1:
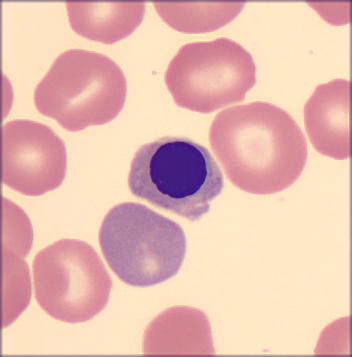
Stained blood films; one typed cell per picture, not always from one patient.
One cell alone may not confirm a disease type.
Erythroblast.
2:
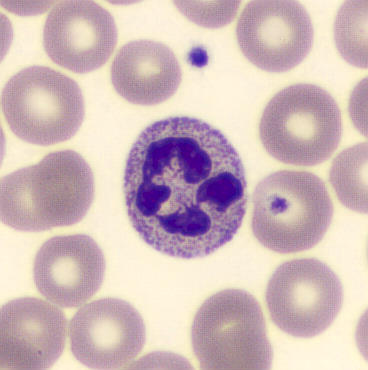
Neutrophil.
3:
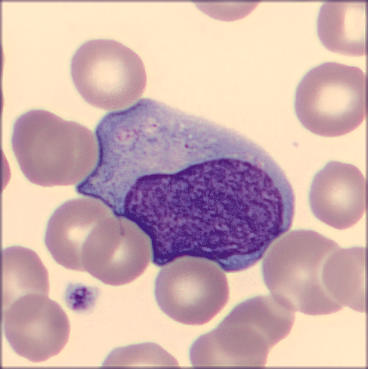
Hyperbasophilic/activated lymphocyte.
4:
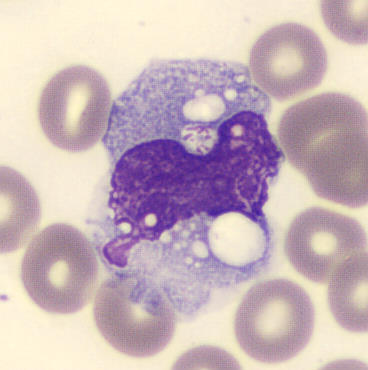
Monocyte.